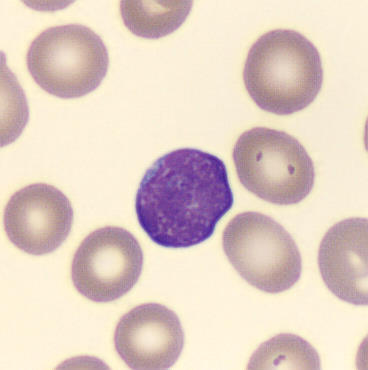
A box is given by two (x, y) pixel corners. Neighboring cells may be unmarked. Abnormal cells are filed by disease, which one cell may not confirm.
Blood smear, cell morphology.
Lymphoblast: (133, 143)-(234, 250)